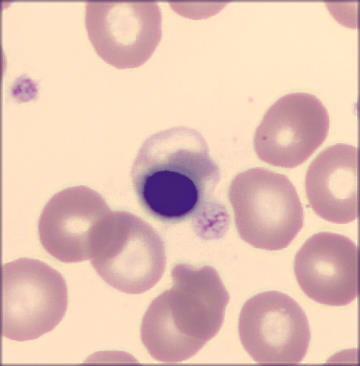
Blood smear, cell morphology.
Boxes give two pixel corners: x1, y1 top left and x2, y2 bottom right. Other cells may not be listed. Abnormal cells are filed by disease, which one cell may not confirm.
x1=129 y1=126 x2=219 y2=219: erythroblast